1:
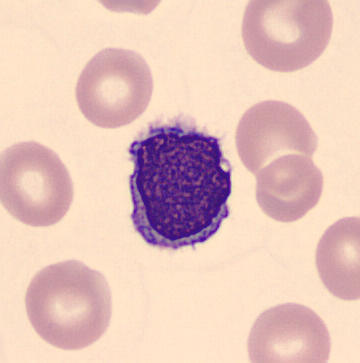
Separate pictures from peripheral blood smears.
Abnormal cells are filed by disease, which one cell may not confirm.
Marginal zone lymphoma cell.
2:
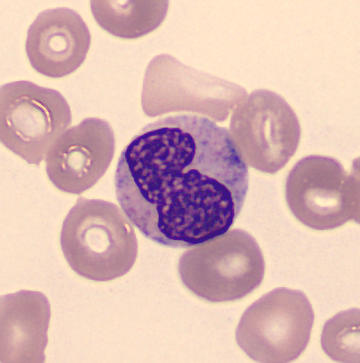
Metamyelocyte.
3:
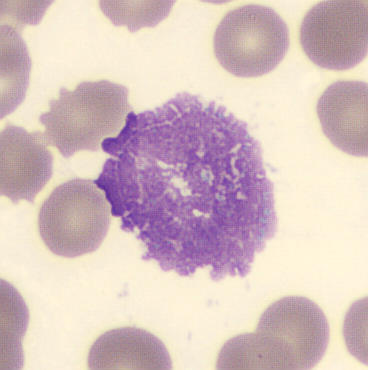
Lysed cell.
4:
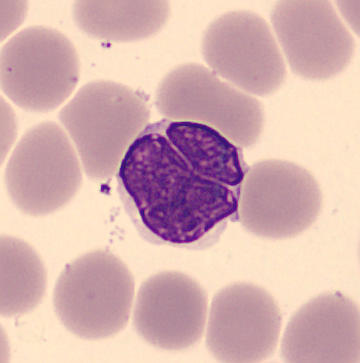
Sézary cell.
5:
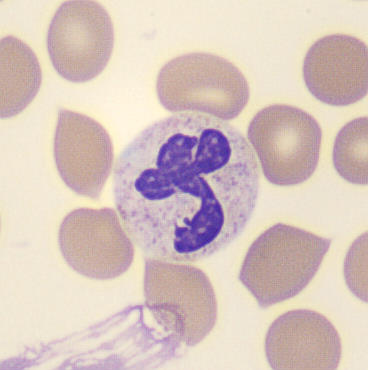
Neutrophil.
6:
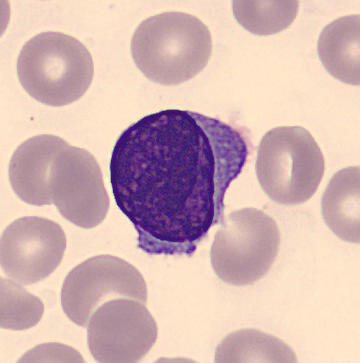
Sézary cell.